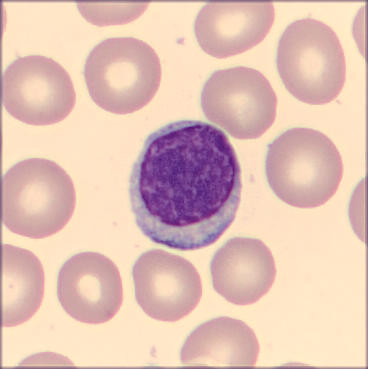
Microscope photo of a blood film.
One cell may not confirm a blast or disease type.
Classified as a lymphocyte.